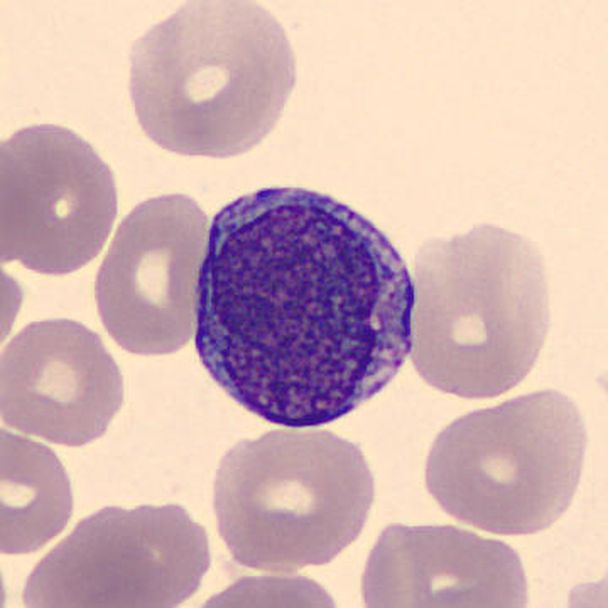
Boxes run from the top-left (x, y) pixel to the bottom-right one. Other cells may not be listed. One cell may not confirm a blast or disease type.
Stained blood film.
Myeloblast: (188, 184) to (416, 430)